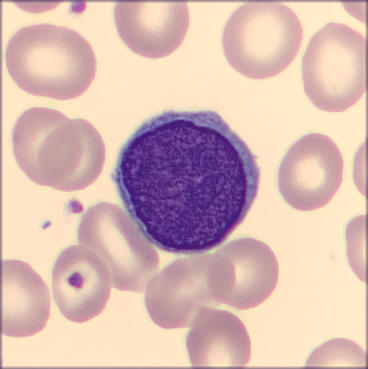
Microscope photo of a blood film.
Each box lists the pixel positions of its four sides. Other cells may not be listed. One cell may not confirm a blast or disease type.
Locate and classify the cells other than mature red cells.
Sézary cell: left=111, top=105, right=260, bottom=254